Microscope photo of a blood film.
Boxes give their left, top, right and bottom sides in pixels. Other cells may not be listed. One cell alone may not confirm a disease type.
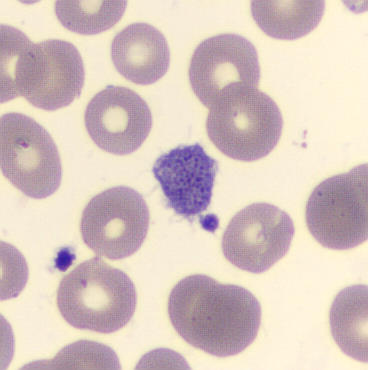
Giant platelet: left=151, top=140, right=219, bottom=219